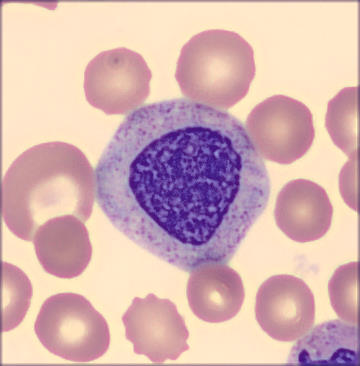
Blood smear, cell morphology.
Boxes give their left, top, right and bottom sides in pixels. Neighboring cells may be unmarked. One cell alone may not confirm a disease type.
left=91, top=97, right=270, bottom=273: myelocyte